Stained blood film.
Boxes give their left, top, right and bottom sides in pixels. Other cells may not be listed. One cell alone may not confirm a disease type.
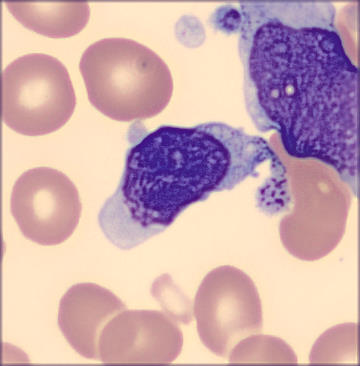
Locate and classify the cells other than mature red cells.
Lymphocyte: left=97, top=119, right=265, bottom=250
Monocyte: left=239, top=0, right=358, bottom=207